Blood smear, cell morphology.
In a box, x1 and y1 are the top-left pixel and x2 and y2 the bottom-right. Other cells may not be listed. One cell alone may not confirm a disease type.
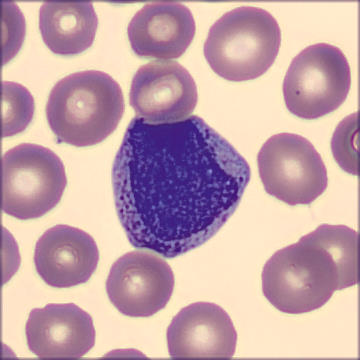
Acute promyelocytic leukemia (AML-M3) cell: x1=108 y1=111 x2=251 y2=260